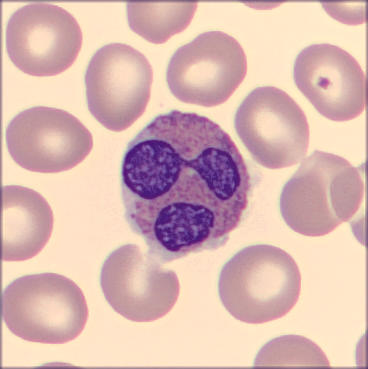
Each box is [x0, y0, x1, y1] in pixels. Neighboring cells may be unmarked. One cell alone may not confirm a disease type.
Microscope photo of a blood film.
[117, 110, 252, 261]: eosinophil